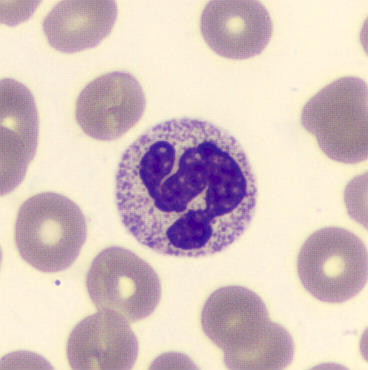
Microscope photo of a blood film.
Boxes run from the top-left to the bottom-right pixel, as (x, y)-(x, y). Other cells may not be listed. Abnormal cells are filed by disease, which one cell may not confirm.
Neutrophil: (112, 114)-(261, 262)